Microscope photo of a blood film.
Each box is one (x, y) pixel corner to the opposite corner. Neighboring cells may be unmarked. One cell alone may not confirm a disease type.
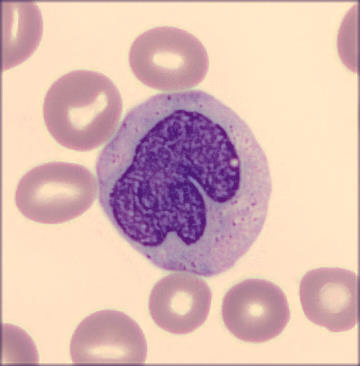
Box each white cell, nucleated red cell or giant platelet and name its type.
Monocyte: (95, 87) to (272, 279)